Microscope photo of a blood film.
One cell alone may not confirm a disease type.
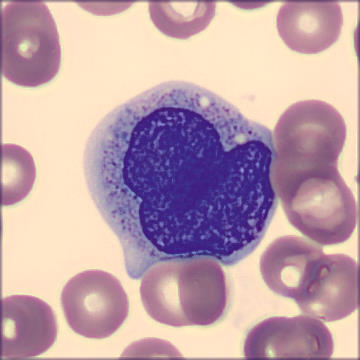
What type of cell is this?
Acute promyelocytic leukemia (AML-M3) cell.